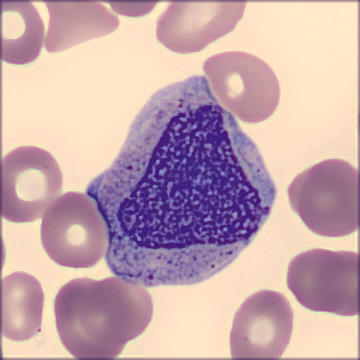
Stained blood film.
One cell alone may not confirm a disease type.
The cell is an acute promyelocytic leukemia (AML-M3) cell.